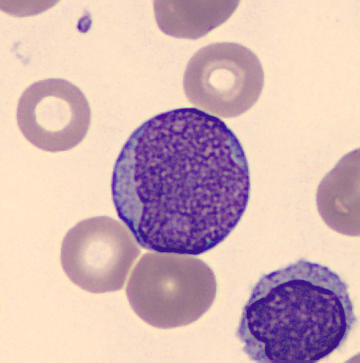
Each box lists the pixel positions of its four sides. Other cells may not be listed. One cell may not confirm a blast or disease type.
Stained blood film.
Myeloblast: left=110, top=104, right=252, bottom=255